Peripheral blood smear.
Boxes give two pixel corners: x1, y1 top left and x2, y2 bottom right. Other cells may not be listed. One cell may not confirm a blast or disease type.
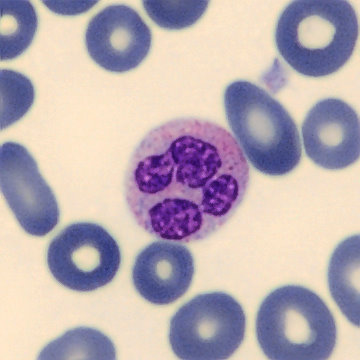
x1=122 y1=114 x2=252 y2=245: neutrophil